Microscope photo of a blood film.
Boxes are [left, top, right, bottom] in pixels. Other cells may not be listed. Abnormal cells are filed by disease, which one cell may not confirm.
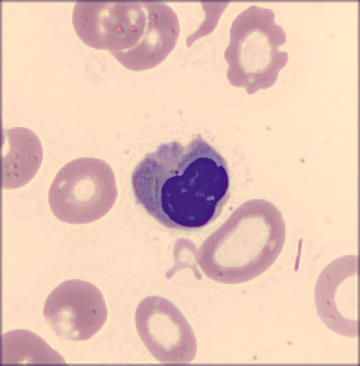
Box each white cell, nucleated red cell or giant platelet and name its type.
Erythroblast: [133, 135, 232, 230]